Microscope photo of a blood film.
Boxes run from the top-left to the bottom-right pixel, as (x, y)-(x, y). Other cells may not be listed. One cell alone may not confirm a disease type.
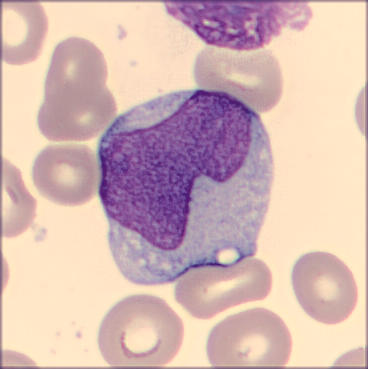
Monoblast: (95, 86)-(273, 289)